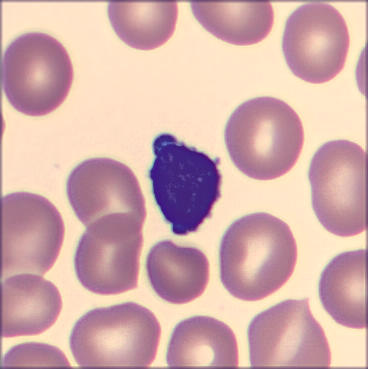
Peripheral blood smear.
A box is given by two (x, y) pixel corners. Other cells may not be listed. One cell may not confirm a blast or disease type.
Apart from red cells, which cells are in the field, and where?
Lymphocyte: (148, 130)-(221, 235)